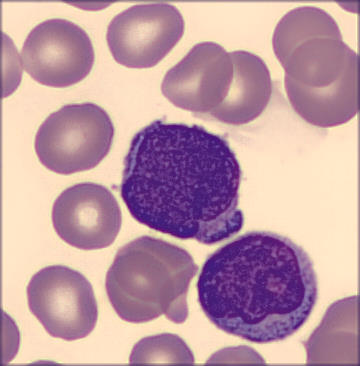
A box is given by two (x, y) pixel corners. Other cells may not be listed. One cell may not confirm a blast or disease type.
Peripheral blood smear.
(121, 118)-(243, 245): acute promyelocytic leukemia (AML-M3) cell
(195, 228)-(318, 344): acute promyelocytic leukemia (AML-M3) cell